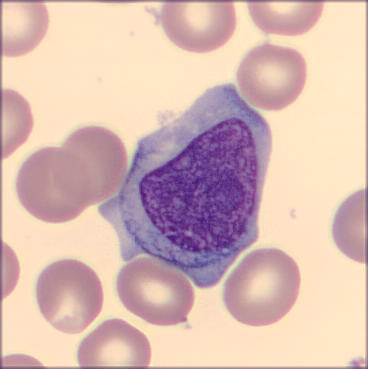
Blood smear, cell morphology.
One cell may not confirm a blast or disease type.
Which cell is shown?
This is a hyperbasophilic/activated lymphocyte.